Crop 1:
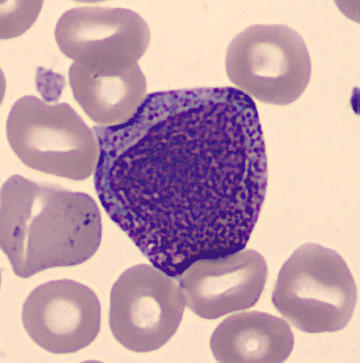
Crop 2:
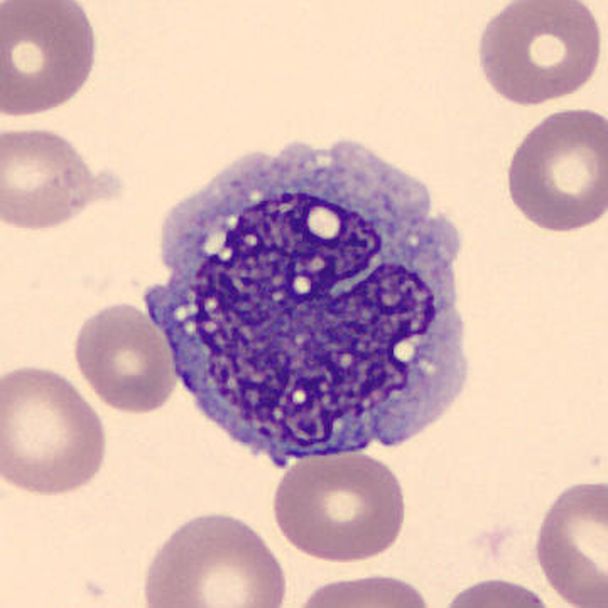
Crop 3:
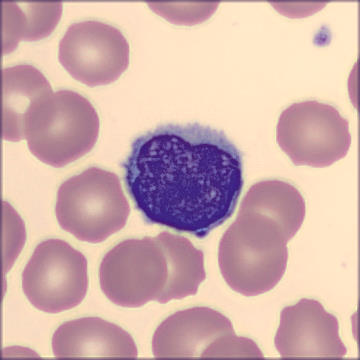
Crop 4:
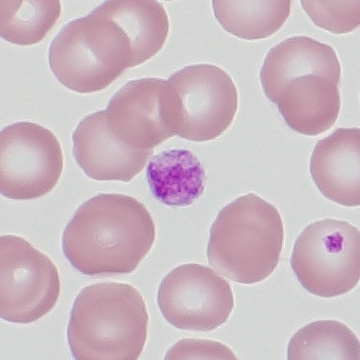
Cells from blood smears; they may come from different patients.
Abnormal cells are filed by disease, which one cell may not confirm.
Crop 1: promyelocyte
Crop 2: monoblast
Crop 3: chronic lymphocytic leukemia cell
Crop 4: giant platelet